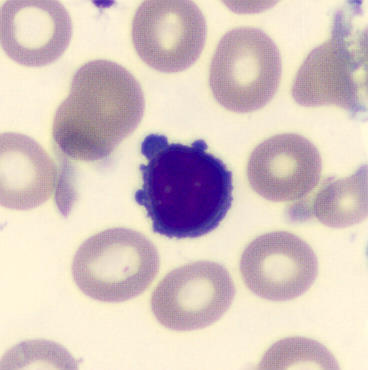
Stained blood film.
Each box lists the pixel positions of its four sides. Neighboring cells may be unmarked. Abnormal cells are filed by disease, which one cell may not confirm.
Lymphocyte: left=132, top=130, right=236, bottom=240